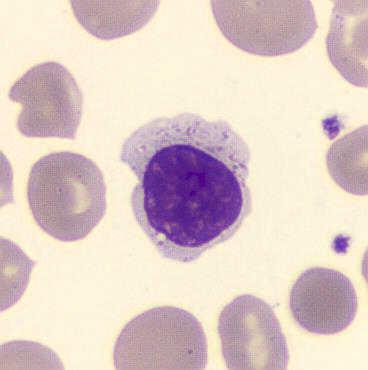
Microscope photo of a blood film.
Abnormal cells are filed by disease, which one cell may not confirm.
The cell is a large granular lymphocyte.